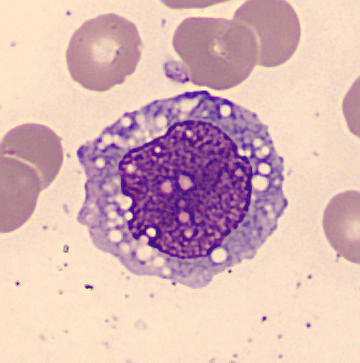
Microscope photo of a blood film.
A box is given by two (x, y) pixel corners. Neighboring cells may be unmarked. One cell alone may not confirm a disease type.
(77, 85)-(286, 289): monoblast